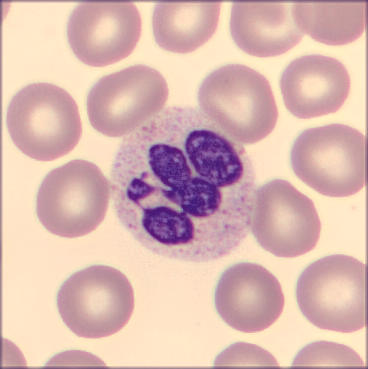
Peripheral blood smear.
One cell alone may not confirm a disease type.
Neutrophil.